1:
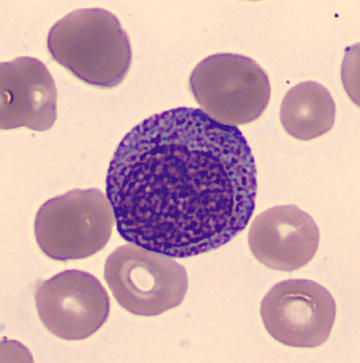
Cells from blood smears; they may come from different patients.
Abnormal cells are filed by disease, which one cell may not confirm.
Promyelocyte.
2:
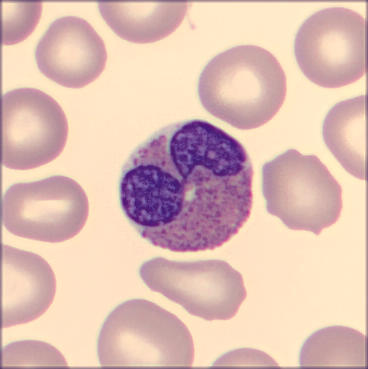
Eosinophil.
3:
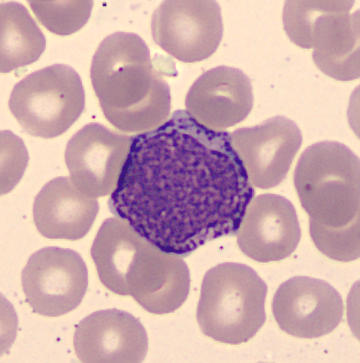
Large granular lymphocyte.
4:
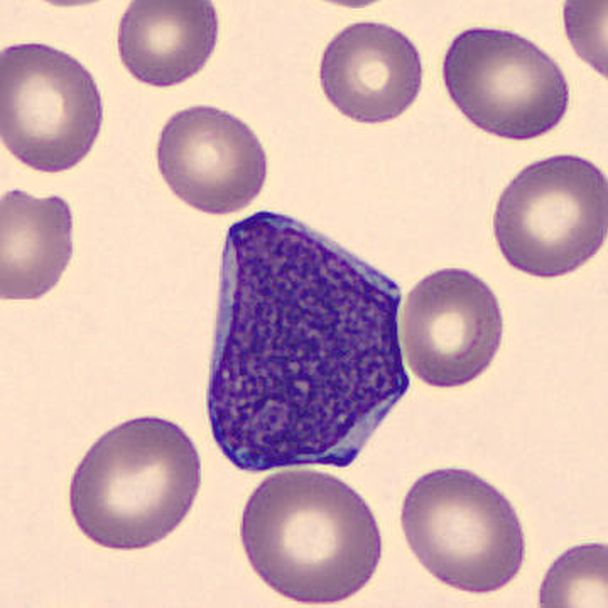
Myeloblast.